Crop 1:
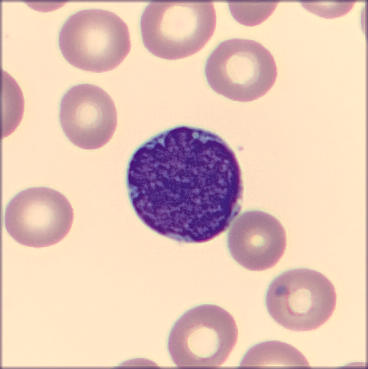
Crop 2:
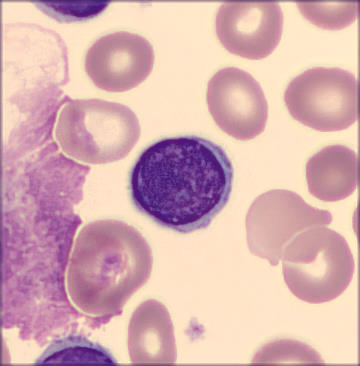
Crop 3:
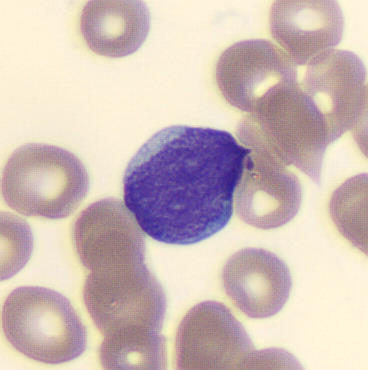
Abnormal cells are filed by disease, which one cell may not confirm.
Separate pictures from peripheral blood smears.
Crop 1: lymphoblast
Crop 2: chronic lymphocytic leukemia cell
Crop 3: undifferentiated blast